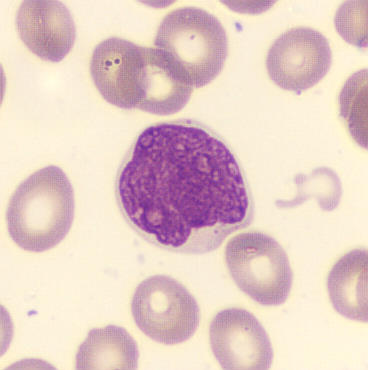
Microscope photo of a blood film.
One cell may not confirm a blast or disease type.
The cell is a lymphoblast.